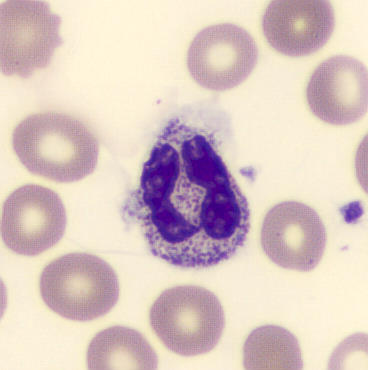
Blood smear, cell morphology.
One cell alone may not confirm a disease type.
Cell type: neutrophil.